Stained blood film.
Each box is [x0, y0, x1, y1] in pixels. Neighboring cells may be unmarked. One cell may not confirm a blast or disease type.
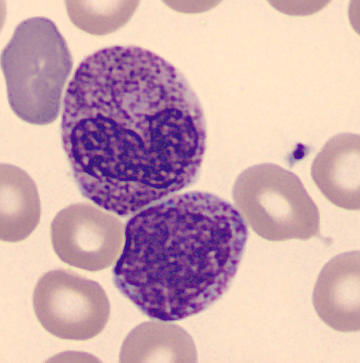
[40, 32, 213, 200]: metamyelocyte
[110, 200, 249, 333]: monocyte